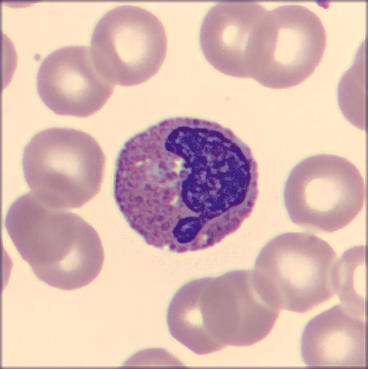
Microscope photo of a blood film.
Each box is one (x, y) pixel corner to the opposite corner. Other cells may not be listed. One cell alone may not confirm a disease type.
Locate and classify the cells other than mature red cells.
Eosinophil: (110, 114) to (260, 256)